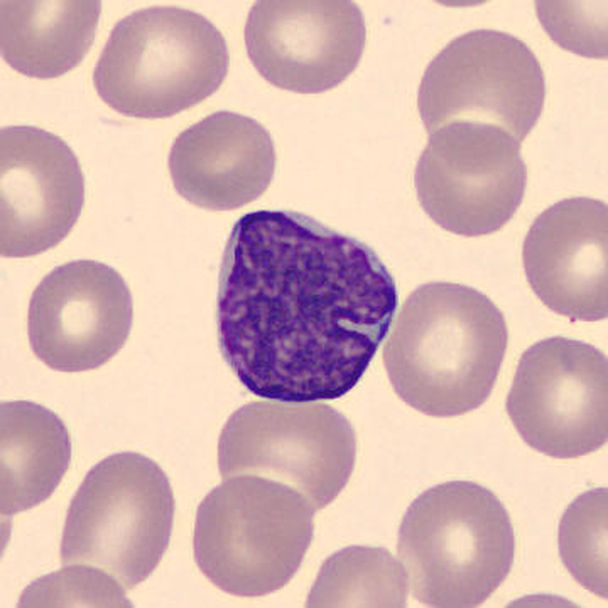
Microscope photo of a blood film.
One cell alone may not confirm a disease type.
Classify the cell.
This is a follicular lymphoma cell.